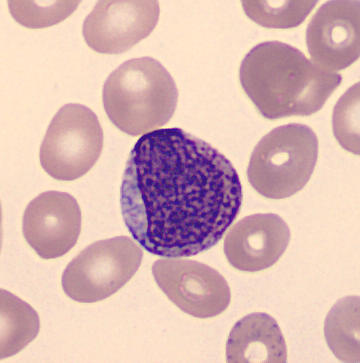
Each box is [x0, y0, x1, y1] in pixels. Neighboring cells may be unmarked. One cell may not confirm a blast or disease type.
Peripheral blood smear.
Myelocyte: [117, 124, 242, 258]